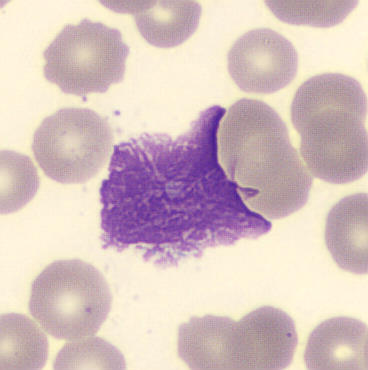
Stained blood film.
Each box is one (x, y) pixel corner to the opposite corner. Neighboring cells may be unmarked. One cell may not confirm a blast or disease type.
Lysed cell: (94, 118) to (269, 271)